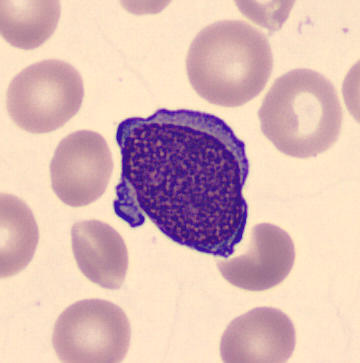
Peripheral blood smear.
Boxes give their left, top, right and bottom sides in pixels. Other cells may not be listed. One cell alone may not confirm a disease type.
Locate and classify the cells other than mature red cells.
Myeloblast: left=113, top=104, right=251, bottom=256